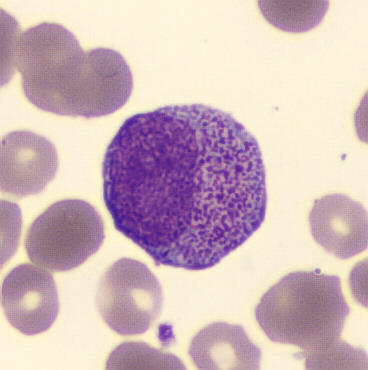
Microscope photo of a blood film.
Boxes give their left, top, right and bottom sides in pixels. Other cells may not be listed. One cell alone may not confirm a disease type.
Promyelocyte or acute promyelocytic leukemia (AML-M3) cell (labeled differently on repeated readings): left=98, top=100, right=271, bottom=272